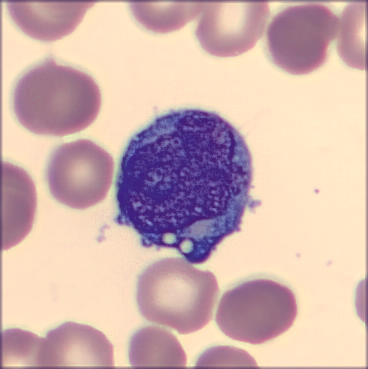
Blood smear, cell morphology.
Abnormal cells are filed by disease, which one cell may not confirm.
Lymphoblast.